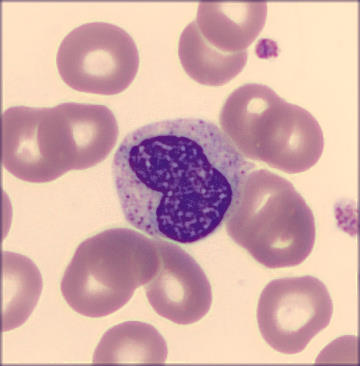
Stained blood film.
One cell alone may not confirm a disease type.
Classified as a metamyelocyte.